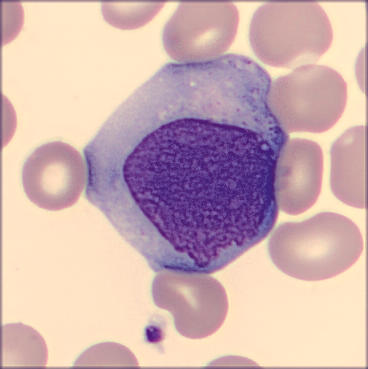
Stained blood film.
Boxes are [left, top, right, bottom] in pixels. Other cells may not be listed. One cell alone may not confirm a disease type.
Hyperbasophilic/activated lymphocyte: [84, 52, 285, 276]